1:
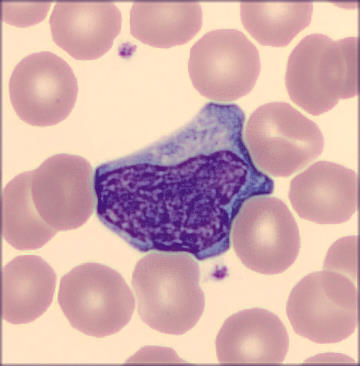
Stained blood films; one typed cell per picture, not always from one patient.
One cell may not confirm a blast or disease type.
Hyperbasophilic/activated lymphocyte.
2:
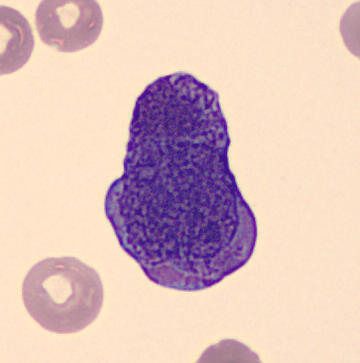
Acute promyelocytic leukemia (AML-M3) cell.